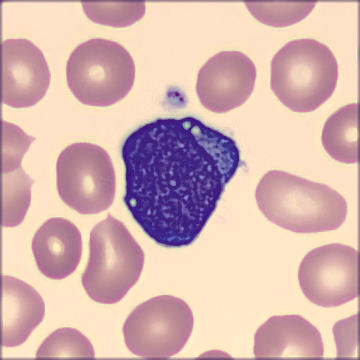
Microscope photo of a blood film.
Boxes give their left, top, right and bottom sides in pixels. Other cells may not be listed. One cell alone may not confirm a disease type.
Lymphoblast: left=119, top=115, right=242, bottom=247